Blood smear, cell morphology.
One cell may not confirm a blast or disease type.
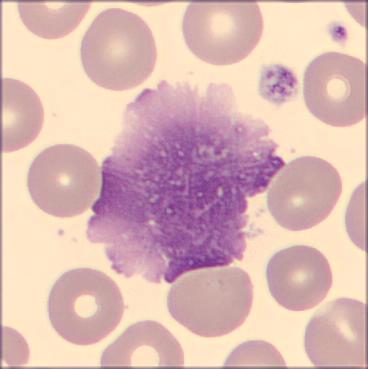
Lysed cell.